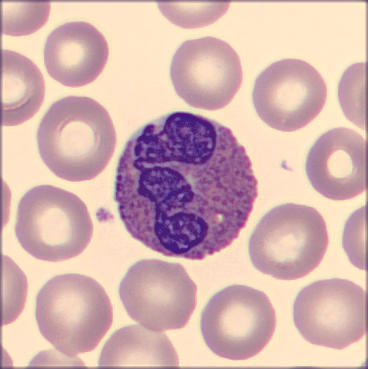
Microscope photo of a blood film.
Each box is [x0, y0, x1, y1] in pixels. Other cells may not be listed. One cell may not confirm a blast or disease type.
[112, 109, 258, 262]: eosinophil